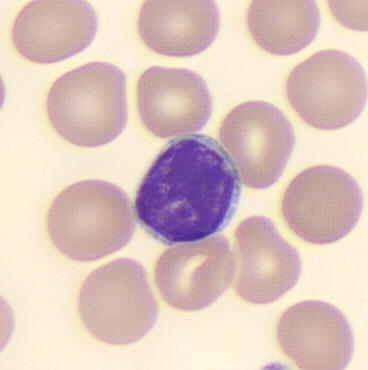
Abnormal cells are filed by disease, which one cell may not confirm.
Blood smear, cell morphology.
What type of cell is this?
This is a chronic lymphocytic leukemia cell.